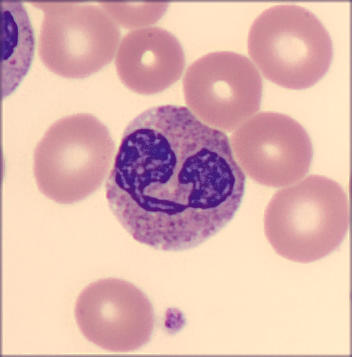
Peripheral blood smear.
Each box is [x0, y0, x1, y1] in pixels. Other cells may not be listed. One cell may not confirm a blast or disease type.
Eosinophil: [0, 1, 35, 102]
Eosinophil: [105, 102, 246, 251]